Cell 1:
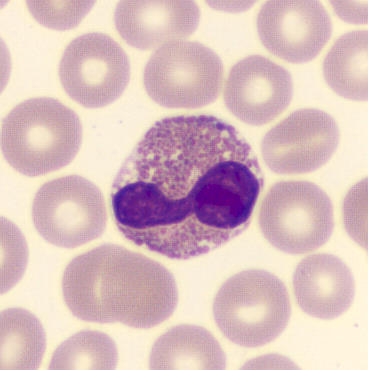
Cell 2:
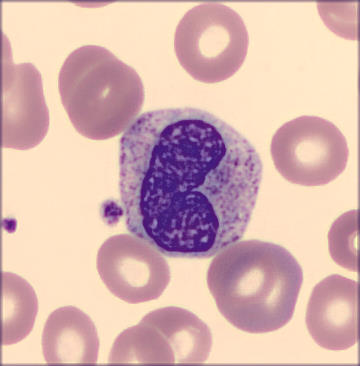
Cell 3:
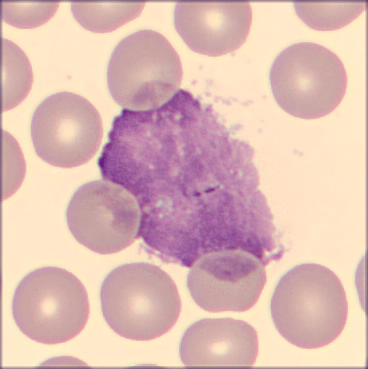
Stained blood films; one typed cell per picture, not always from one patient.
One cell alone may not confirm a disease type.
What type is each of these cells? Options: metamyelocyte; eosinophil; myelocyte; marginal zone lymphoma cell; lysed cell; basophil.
Cell 1: eosinophil
Cell 2: metamyelocyte
Cell 3: lysed cell